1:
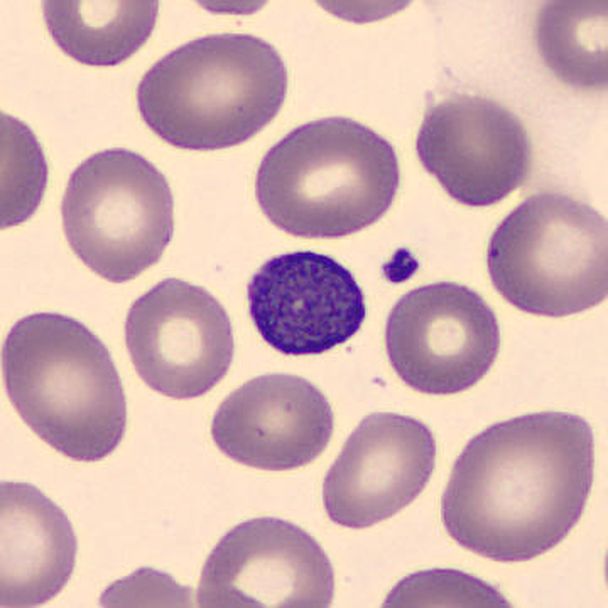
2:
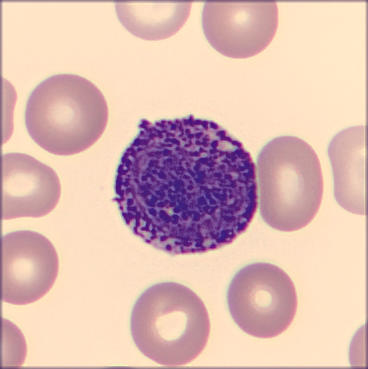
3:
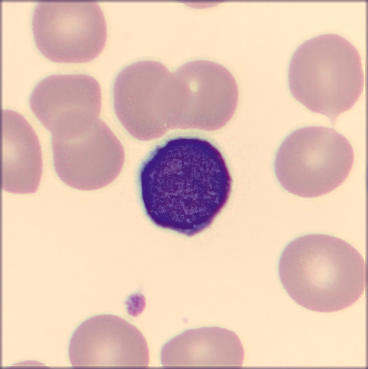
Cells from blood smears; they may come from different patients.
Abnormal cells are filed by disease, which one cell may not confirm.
1: giant platelet
2: basophil
3: lymphocyte